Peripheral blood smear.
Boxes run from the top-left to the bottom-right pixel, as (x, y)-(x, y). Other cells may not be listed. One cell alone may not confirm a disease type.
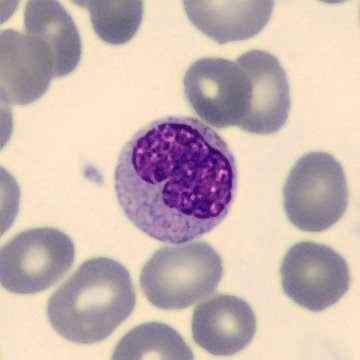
Metamyelocyte: (111, 114)-(241, 245)